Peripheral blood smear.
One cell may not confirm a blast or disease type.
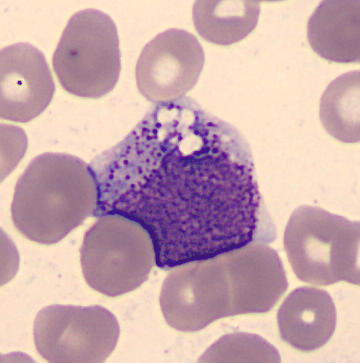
The cell is a promyelocyte.